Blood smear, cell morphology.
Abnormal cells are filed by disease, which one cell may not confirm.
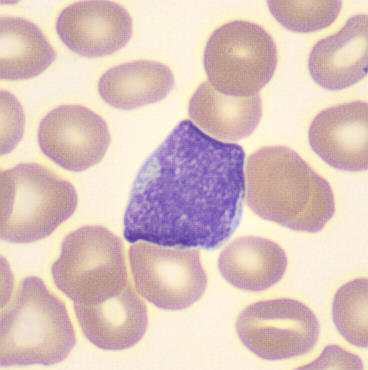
This is an undifferentiated blast.